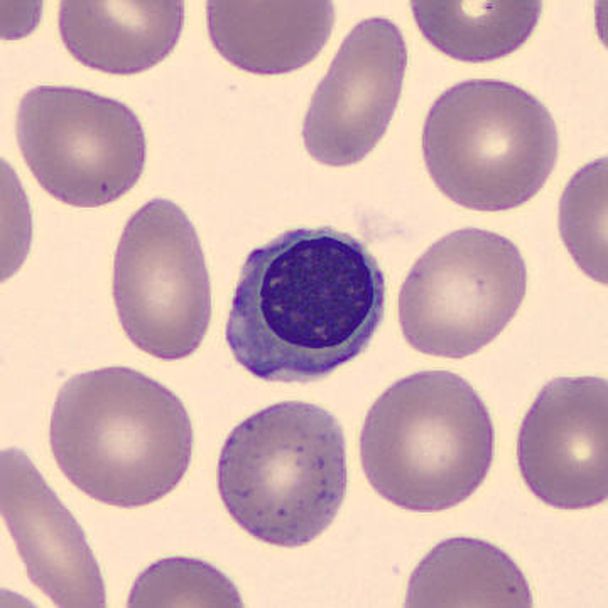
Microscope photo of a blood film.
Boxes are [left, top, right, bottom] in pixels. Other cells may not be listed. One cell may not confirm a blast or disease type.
Erythroblast: [225, 220, 385, 382]